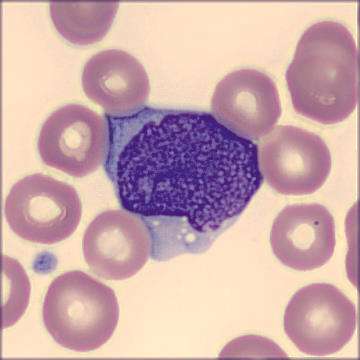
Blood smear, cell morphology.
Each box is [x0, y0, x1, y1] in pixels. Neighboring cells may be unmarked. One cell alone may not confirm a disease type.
[100, 101, 265, 259]: myeloblast